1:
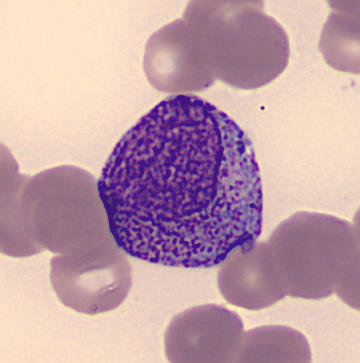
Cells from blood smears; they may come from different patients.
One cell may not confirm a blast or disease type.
Promyelocyte.
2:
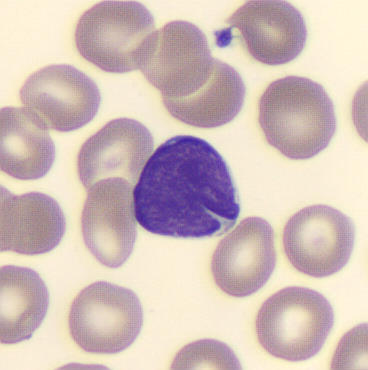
Follicular lymphoma cell.
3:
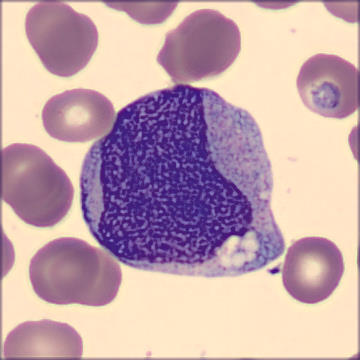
Acute promyelocytic leukemia (AML-M3) cell.